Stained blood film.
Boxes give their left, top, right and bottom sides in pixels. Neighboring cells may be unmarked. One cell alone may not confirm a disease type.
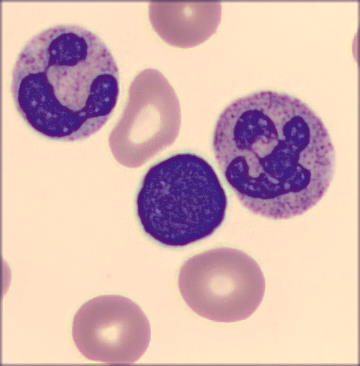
Lymphoblast: left=133, top=151, right=226, bottom=246